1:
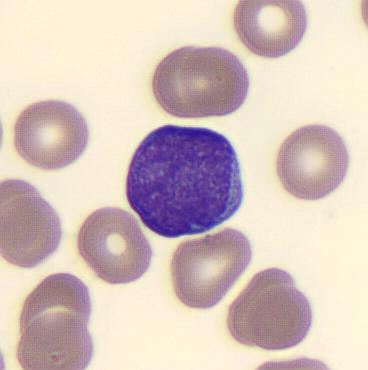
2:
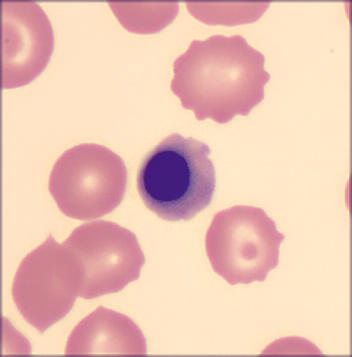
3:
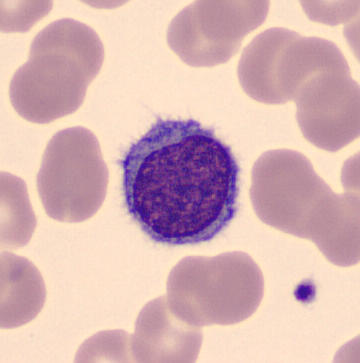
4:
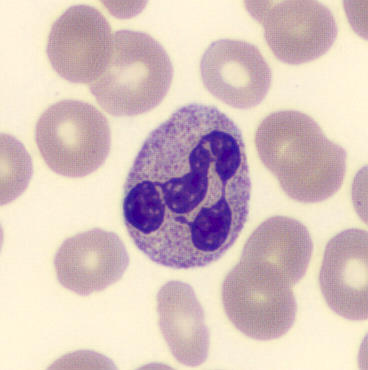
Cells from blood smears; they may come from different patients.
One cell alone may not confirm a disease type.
1: undifferentiated blast
2: erythroblast
3: marginal zone lymphoma cell
4: neutrophil